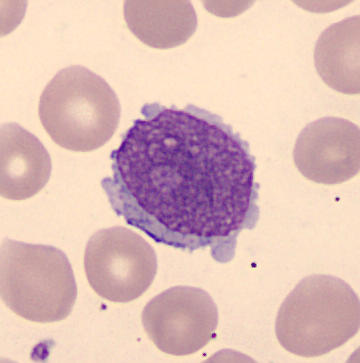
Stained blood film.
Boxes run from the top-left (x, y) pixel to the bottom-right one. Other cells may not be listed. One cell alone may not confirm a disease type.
(101, 99) to (258, 256): mantle cell lymphoma cell